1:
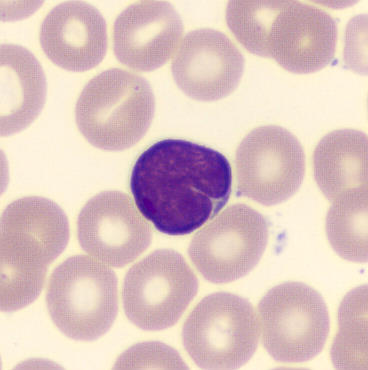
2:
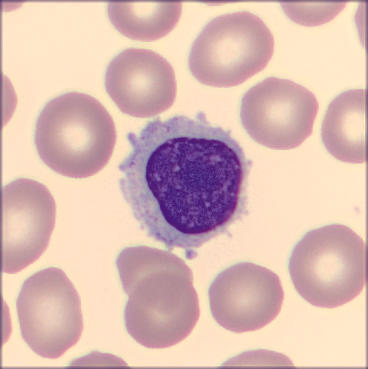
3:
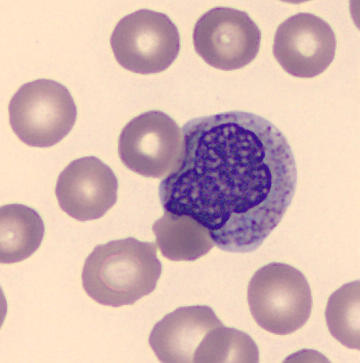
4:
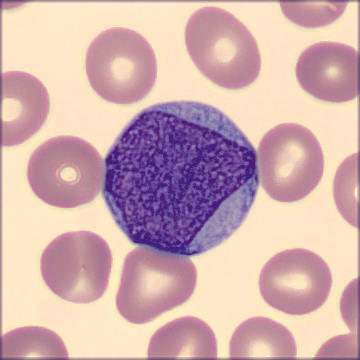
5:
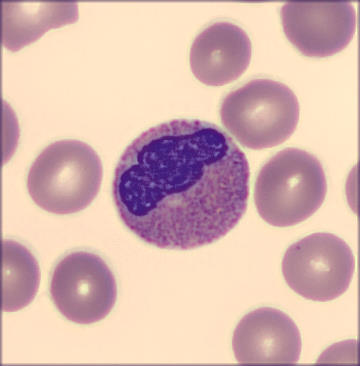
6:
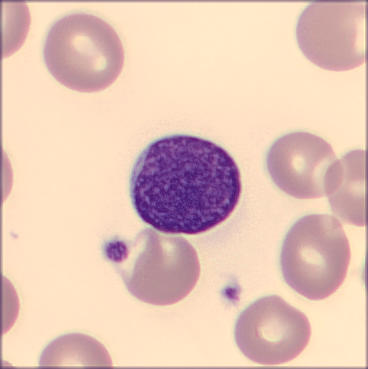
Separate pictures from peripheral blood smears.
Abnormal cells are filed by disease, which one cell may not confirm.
1: follicular lymphoma cell
2: lymphocyte
3: metamyelocyte
4: acute promyelocytic leukemia (AML-M3) cell
5: eosinophil
6: lymphoblast